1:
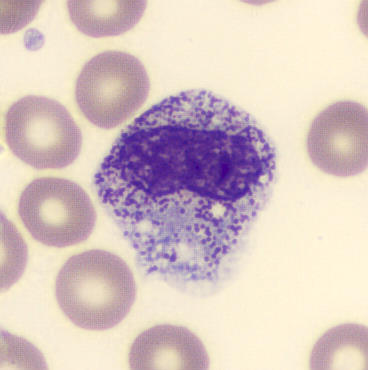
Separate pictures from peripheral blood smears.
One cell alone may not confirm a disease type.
Metamyelocyte.
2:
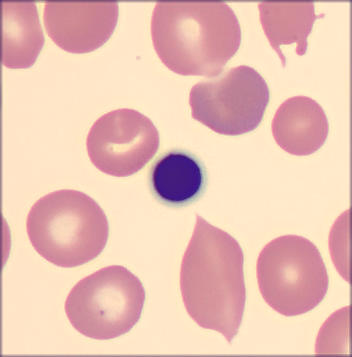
Erythroblast.
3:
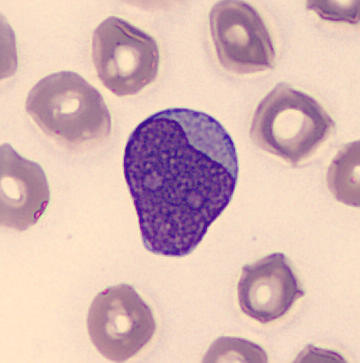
Myeloblast.